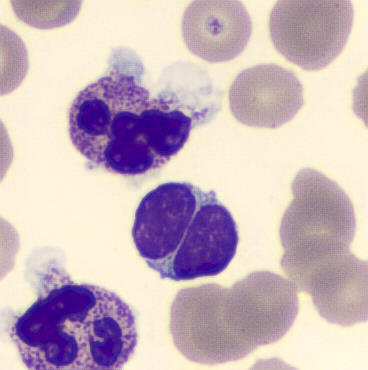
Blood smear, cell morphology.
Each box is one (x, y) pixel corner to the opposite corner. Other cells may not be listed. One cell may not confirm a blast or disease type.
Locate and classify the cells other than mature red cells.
3 cells are marked: neutrophil (2) and chronic lymphocytic leukemia cell (1).
Neutrophil: (8, 277) to (129, 370)
Neutrophil: (49, 48) to (204, 178)
Chronic lymphocytic leukemia cell: (130, 178) to (240, 283)